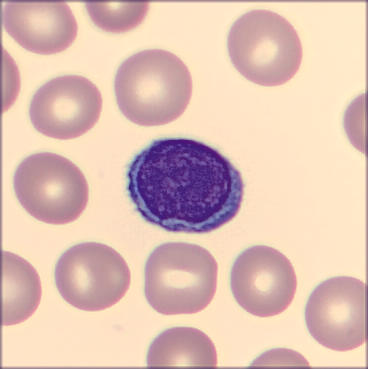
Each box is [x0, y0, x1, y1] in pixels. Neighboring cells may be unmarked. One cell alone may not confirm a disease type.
Microscope photo of a blood film.
[124, 134, 245, 235]: lymphocyte